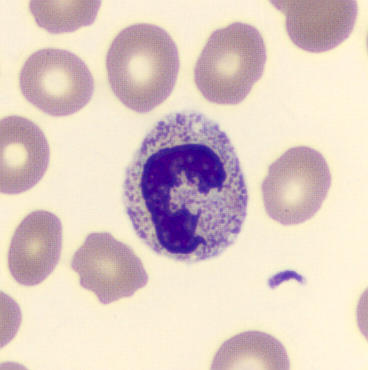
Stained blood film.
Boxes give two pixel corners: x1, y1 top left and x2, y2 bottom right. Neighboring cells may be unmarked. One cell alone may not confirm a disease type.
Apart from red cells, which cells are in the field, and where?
Neutrophil: x1=122 y1=109 x2=252 y2=265